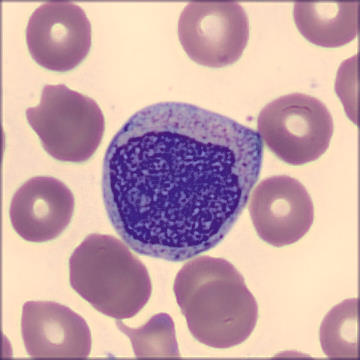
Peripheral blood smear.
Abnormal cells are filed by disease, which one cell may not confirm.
Classified as an acute promyelocytic leukemia (AML-M3) cell.